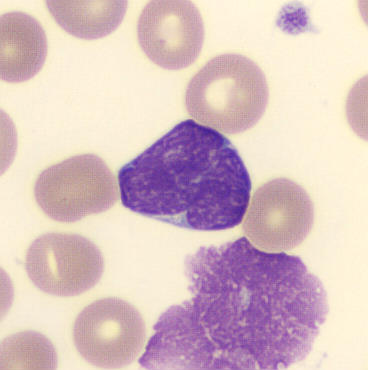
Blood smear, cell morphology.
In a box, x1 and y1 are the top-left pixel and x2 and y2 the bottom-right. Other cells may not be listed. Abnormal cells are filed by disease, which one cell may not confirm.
x1=117 y1=117 x2=254 y2=233: mantle cell lymphoma cell
x1=144 y1=235 x2=329 y2=368: lysed cell